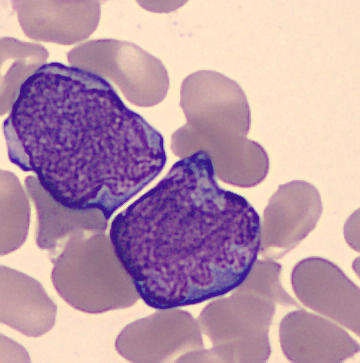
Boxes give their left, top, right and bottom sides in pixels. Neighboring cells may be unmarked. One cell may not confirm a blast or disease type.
Blood smear, cell morphology.
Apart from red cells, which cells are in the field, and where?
Myeloblast: left=2, top=62, right=163, bottom=239
Myeloblast: left=109, top=152, right=261, bottom=310